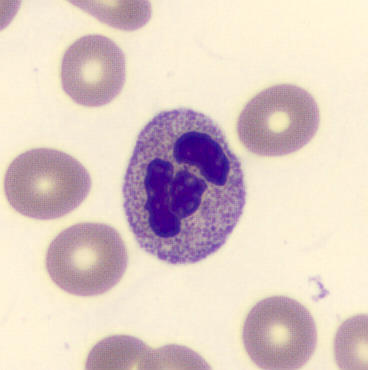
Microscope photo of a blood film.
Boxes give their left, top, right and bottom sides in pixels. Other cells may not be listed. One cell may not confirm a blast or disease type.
Neutrophil: left=117, top=105, right=249, bottom=268